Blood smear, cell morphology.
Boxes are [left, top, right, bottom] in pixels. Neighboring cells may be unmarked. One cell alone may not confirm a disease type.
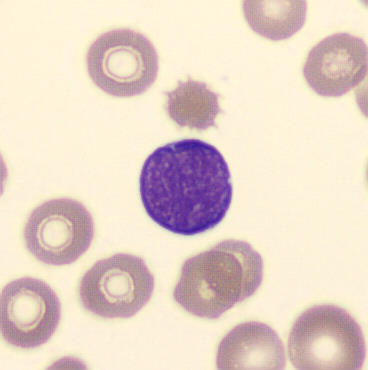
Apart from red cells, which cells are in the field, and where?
Lymphoblast: [136, 135, 236, 239]